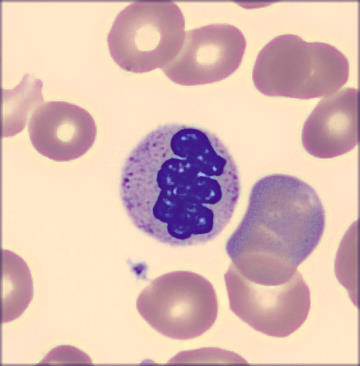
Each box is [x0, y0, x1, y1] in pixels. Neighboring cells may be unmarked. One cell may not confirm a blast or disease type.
Microscope photo of a blood film.
Neutrophil: [117, 122, 241, 247]